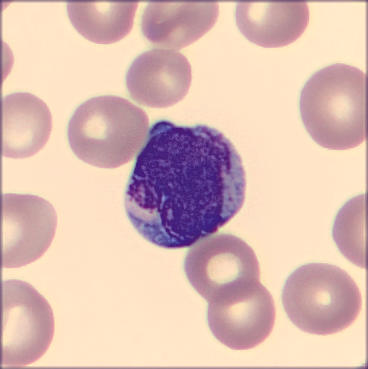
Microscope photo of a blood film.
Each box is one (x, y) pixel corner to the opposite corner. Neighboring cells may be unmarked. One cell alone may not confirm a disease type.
Myeloblast: (123, 118) to (247, 249)